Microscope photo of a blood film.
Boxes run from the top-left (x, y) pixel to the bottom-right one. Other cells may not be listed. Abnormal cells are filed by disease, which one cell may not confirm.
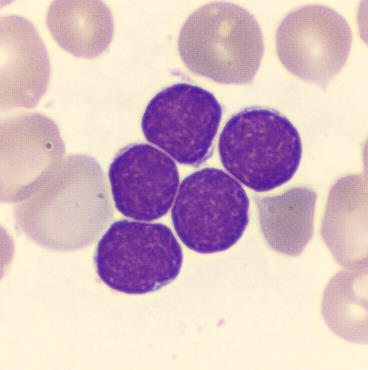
Follicular lymphoma cell: (92, 218) to (184, 295)
Follicular lymphoma cell: (106, 143) to (178, 220)
Follicular lymphoma cell: (140, 81) to (222, 165)
Follicular lymphoma cell: (218, 104) to (303, 192)
4 cells are marked: follicular lymphoma cell (4).